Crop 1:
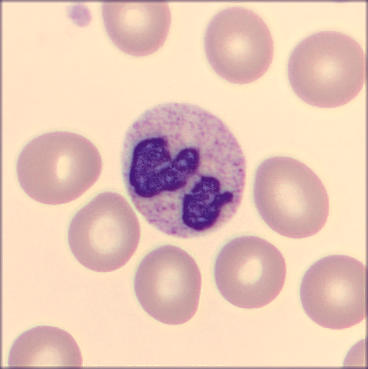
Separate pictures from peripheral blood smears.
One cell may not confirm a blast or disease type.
Neutrophil.
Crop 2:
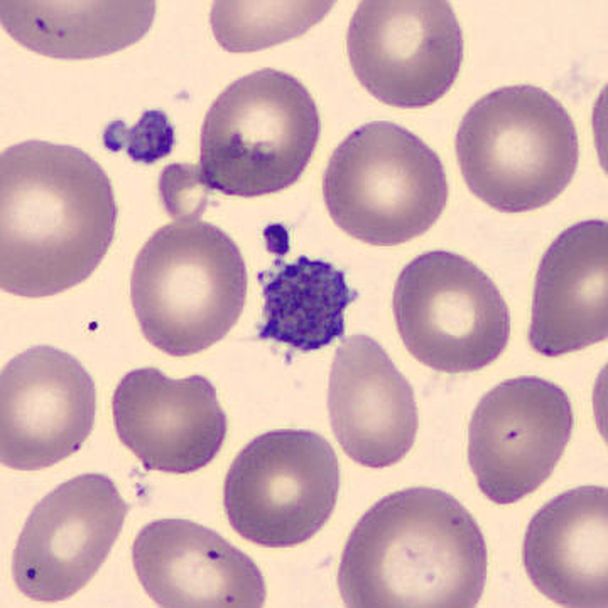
Giant platelet.
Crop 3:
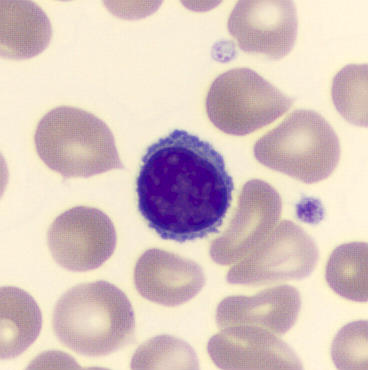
Marginal zone lymphoma cell.
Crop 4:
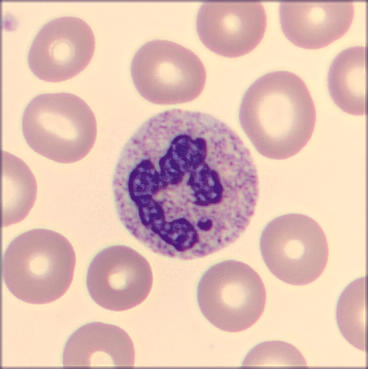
Neutrophil.
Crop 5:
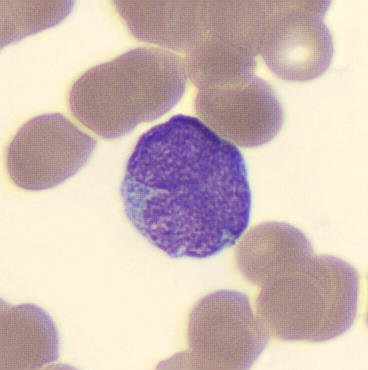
Undifferentiated blast.
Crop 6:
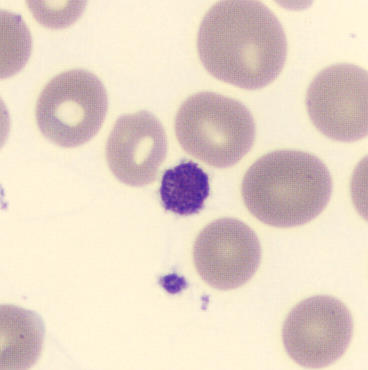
Giant platelet.